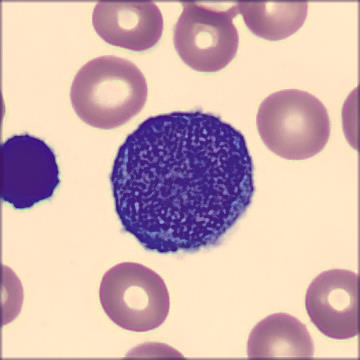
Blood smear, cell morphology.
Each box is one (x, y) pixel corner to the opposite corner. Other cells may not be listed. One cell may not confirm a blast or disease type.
Acute promyelocytic leukemia (AML-M3) cell: (108, 107) to (257, 256)